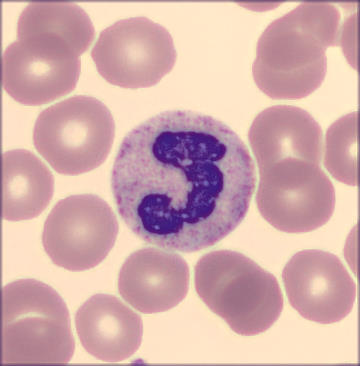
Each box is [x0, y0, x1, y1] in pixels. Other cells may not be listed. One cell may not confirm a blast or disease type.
Stained blood film.
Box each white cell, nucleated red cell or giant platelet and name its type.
Neutrophil: [110, 106, 254, 254]